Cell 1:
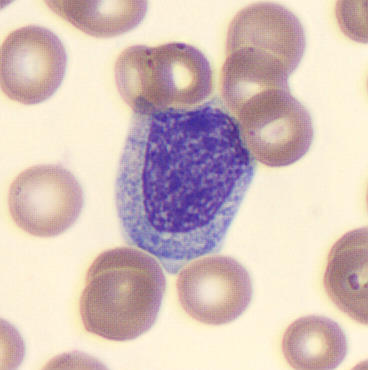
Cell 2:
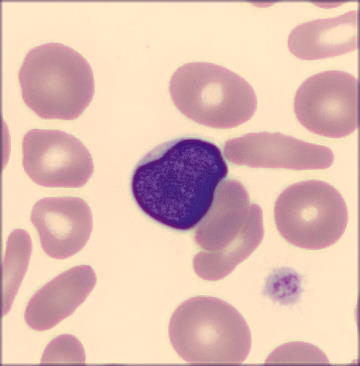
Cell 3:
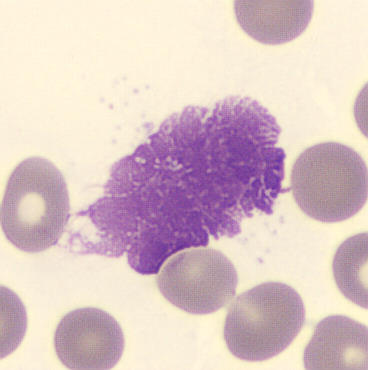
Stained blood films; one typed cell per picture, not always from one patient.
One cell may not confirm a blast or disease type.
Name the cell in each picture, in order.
Cell 1: myelocyte
Cell 2: lymphoblast
Cell 3: lysed cell